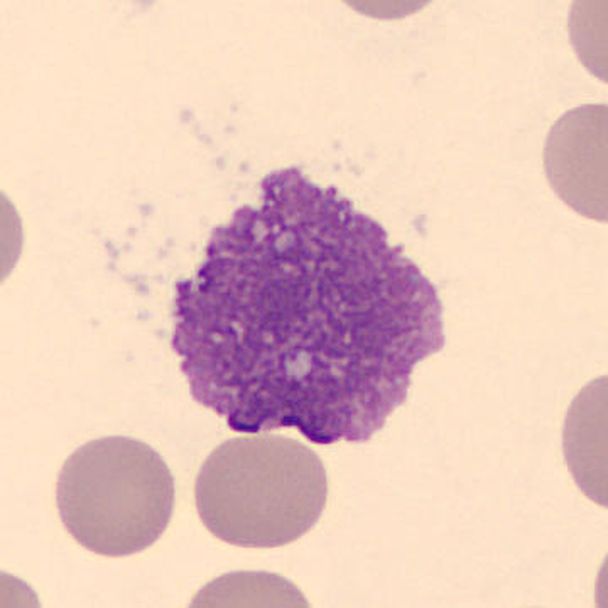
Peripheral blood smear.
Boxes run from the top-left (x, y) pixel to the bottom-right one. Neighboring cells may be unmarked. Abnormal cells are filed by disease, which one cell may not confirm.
(167, 169) to (444, 448): lysed cell